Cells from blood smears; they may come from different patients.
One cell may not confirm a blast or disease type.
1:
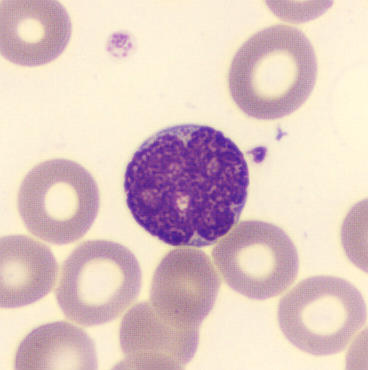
Undifferentiated blast or myeloblast (labeled differently on repeated readings).
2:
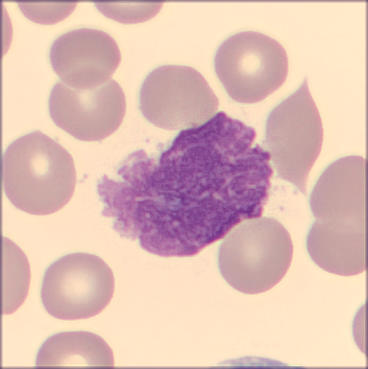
Lysed cell.